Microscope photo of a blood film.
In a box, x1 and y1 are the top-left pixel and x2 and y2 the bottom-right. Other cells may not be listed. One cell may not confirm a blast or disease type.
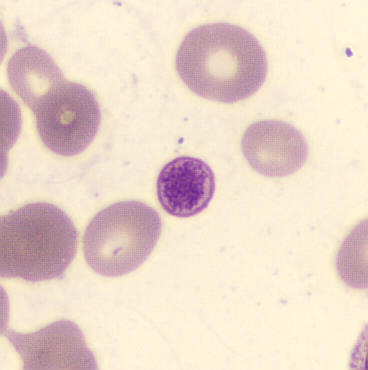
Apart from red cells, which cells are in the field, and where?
Giant platelet: x1=154 y1=154 x2=217 y2=221